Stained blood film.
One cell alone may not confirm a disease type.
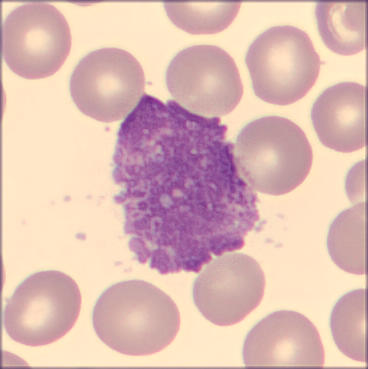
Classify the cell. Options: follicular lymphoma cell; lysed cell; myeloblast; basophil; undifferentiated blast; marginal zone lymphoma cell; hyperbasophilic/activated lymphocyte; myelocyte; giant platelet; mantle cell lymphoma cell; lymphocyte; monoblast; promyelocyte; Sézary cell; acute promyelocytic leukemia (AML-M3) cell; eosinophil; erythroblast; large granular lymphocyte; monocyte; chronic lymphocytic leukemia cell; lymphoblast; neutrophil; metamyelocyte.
Lysed cell.